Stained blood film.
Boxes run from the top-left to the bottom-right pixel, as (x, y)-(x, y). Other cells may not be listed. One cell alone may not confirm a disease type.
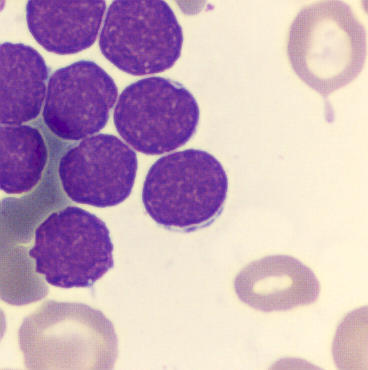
Follicular lymphoma cell: (31, 207)-(116, 288)
Follicular lymphoma cell: (32, 131)-(139, 204)
Follicular lymphoma cell: (94, 0)-(183, 75)
Follicular lymphoma cell: (114, 71)-(204, 146)
Follicular lymphoma cell: (140, 148)-(230, 234)
5 cells are marked: follicular lymphoma cell (5).